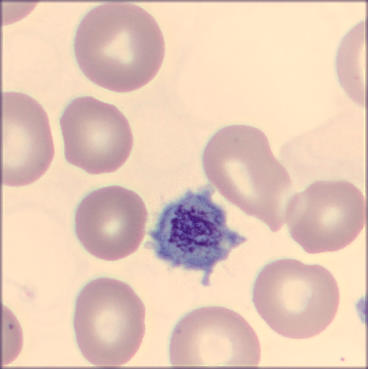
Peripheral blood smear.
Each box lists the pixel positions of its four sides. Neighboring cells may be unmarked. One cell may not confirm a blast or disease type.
Giant platelet: left=149, top=187, right=237, bottom=274